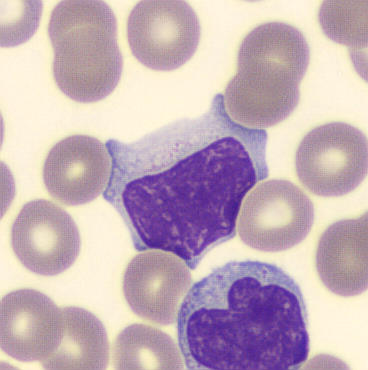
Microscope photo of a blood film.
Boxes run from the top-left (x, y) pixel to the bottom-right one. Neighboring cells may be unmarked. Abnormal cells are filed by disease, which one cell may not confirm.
(101, 107) to (270, 269): hyperbasophilic/activated lymphocyte
(168, 255) to (321, 370): hyperbasophilic/activated lymphocyte